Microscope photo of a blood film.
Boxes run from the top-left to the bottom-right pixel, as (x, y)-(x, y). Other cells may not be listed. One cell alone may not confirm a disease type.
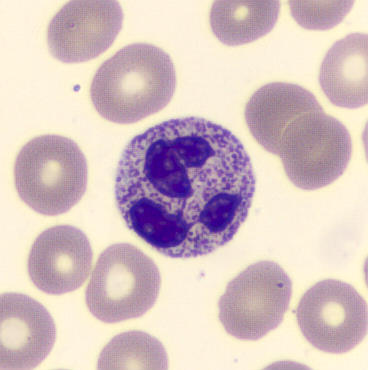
Neutrophil: (111, 113)-(259, 262)